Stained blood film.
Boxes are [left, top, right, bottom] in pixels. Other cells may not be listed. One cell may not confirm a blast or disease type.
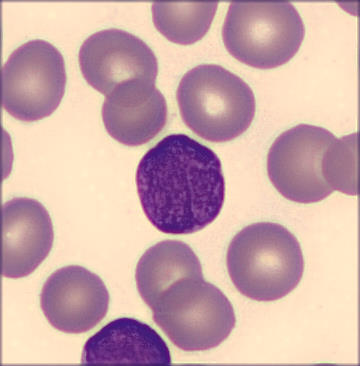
Follicular lymphoma cell: [81, 298, 164, 357]
Follicular lymphoma cell: [133, 133, 226, 236]